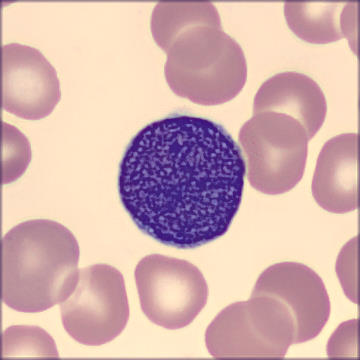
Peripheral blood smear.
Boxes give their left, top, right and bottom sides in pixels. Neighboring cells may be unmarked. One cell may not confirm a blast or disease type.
left=116, top=111, right=248, bottom=251: undifferentiated blast